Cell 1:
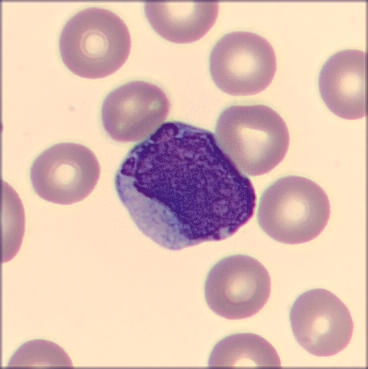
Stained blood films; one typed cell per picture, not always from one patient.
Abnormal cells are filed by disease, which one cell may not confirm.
Undifferentiated blast.
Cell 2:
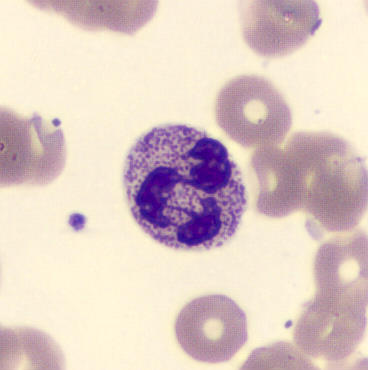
Neutrophil.
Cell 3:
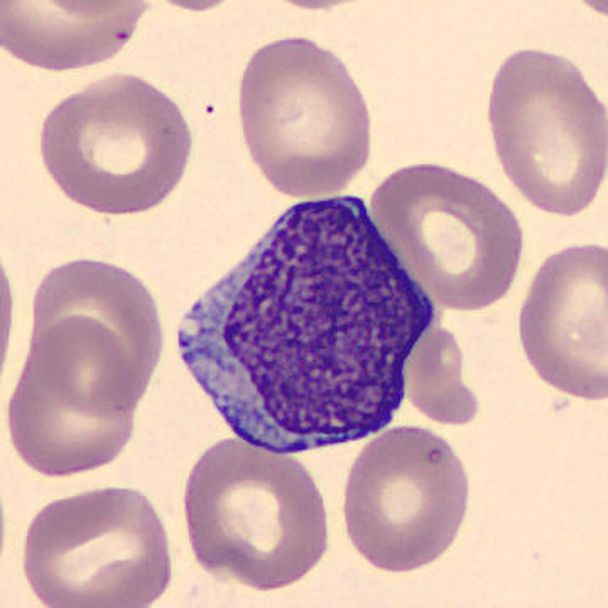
Myeloblast.
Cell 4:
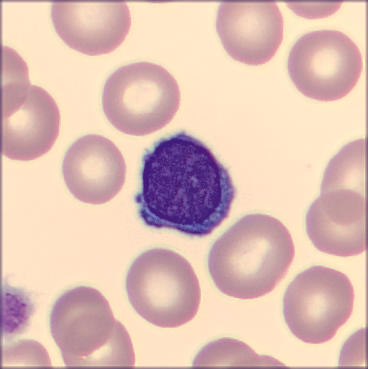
Lymphocyte.